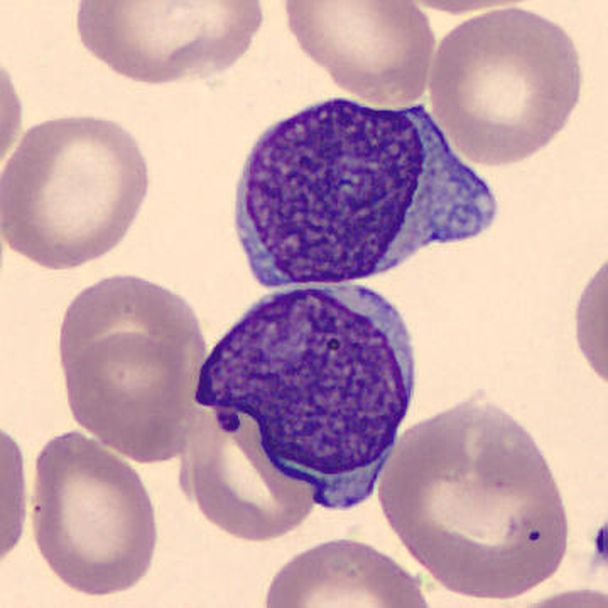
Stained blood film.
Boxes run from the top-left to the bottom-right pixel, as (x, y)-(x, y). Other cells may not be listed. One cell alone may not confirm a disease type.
(192, 280)-(419, 514): myeloblast
(229, 97)-(490, 292): myeloblast